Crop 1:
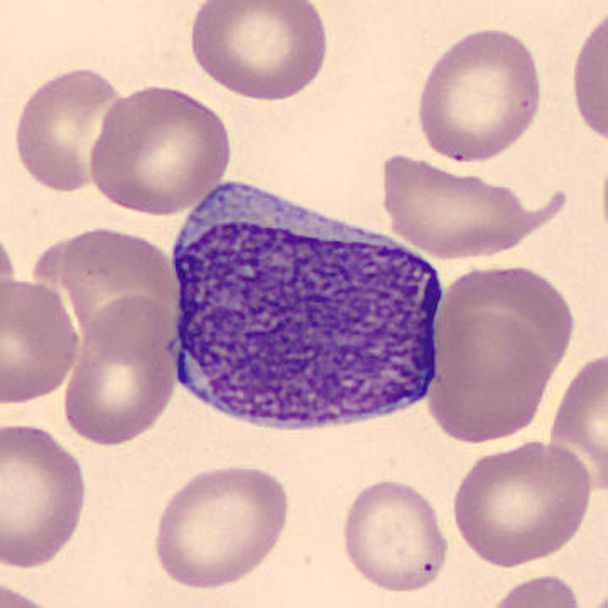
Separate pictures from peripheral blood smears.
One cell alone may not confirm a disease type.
Myeloblast.
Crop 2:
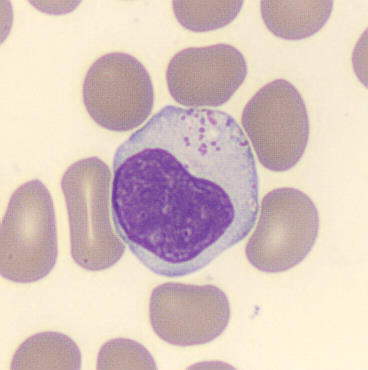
Large granular lymphocyte.
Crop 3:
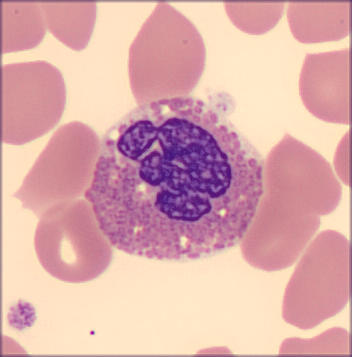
Eosinophil.